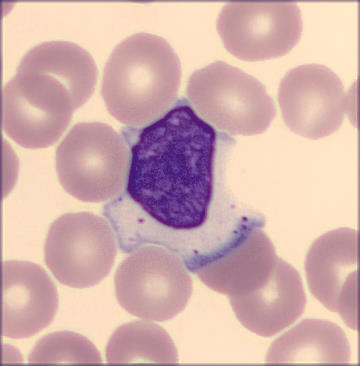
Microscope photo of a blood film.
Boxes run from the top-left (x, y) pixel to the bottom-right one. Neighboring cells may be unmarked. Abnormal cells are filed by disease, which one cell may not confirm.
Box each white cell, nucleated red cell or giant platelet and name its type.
Large granular lymphocyte: (107, 98) to (224, 272)